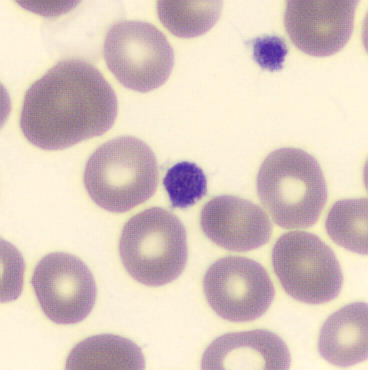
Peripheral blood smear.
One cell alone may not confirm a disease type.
Cell type: giant platelet.